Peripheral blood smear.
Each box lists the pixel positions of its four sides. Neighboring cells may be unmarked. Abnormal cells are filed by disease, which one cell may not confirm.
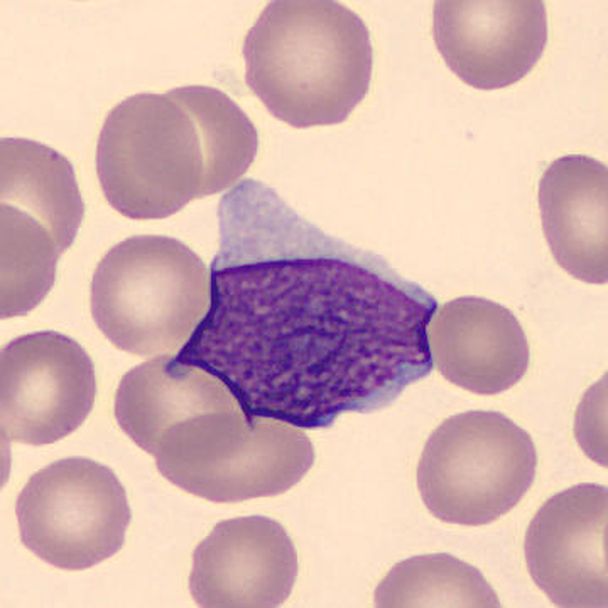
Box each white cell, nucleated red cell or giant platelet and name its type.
Myeloblast: left=174, top=182, right=441, bottom=432